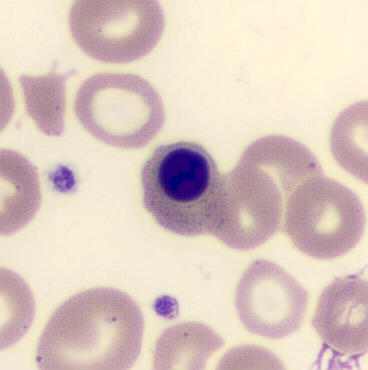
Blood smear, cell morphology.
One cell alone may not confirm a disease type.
Erythroblast.